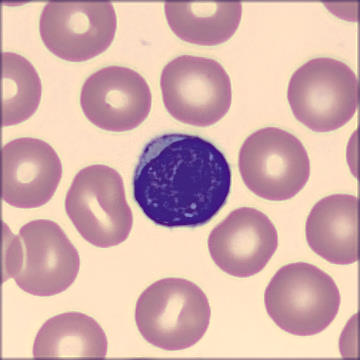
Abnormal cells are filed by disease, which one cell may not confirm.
Peripheral blood smear.
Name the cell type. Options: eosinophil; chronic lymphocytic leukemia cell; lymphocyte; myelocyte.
This is a chronic lymphocytic leukemia cell.